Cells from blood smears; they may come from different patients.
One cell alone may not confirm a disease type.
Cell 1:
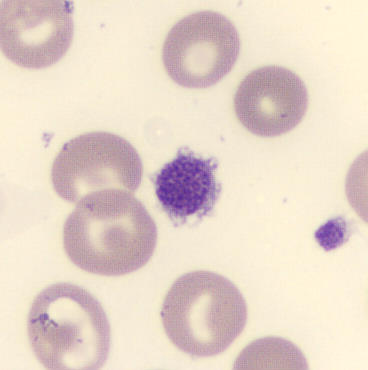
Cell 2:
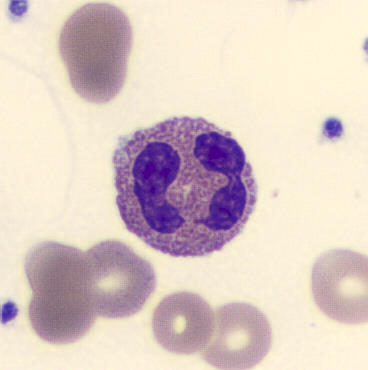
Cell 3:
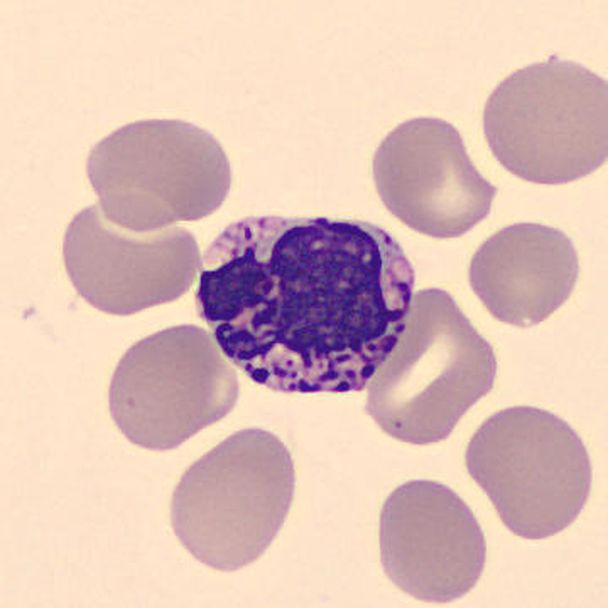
Cell 1: giant platelet
Cell 2: eosinophil
Cell 3: basophil